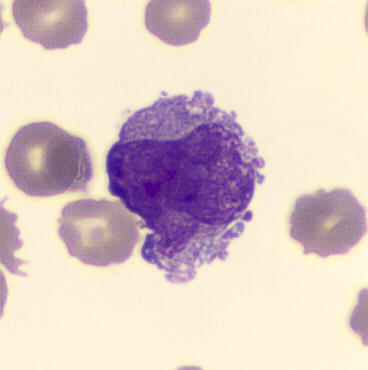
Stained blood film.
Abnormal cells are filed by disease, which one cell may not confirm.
Acute promyelocytic leukemia (AML-M3) cell.